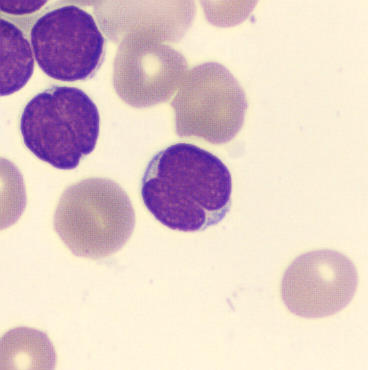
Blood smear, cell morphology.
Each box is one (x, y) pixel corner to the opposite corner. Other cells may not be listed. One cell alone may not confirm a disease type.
(30, 3) to (104, 83): follicular lymphoma cell
(139, 139) to (236, 234): follicular lymphoma cell